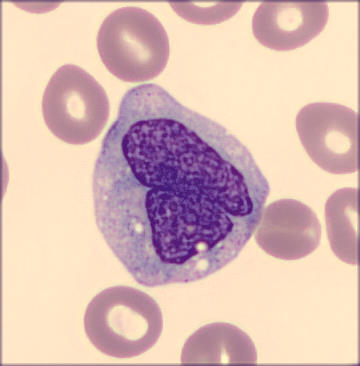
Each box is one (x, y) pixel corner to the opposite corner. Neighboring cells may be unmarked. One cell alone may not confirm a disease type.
Microscope photo of a blood film.
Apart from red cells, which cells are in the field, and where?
Monocyte: (89, 81) to (265, 291)